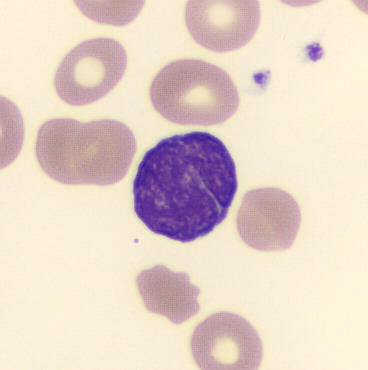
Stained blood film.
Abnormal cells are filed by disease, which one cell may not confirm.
Mantle cell lymphoma cell.